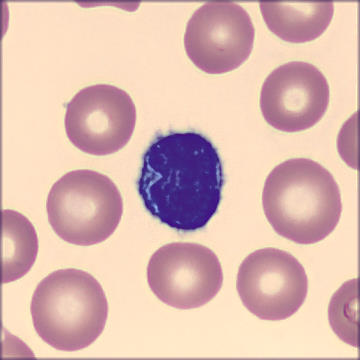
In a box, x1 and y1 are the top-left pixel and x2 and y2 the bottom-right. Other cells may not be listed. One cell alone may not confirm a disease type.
Blood smear, cell morphology.
Chronic lymphocytic leukemia cell: x1=58 y1=0 x2=151 y2=9
Chronic lymphocytic leukemia cell: x1=136 y1=127 x2=226 y2=232